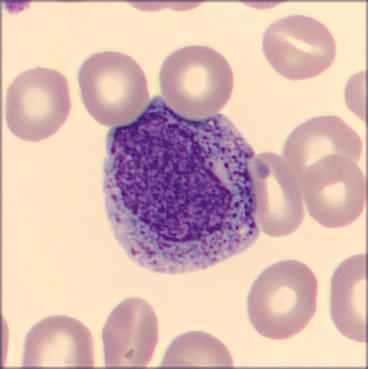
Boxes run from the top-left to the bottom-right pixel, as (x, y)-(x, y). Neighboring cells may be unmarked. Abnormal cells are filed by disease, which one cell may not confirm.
Microscope photo of a blood film.
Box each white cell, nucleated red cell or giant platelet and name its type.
Myelocyte: (98, 97)-(262, 277)